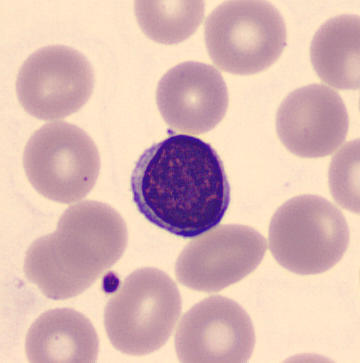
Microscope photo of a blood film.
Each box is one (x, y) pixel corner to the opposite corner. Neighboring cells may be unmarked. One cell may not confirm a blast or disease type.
(130, 134) to (231, 238): chronic lymphocytic leukemia cell